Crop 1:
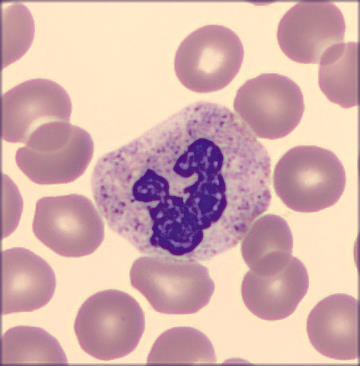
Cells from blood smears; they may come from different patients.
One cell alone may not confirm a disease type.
Neutrophil.
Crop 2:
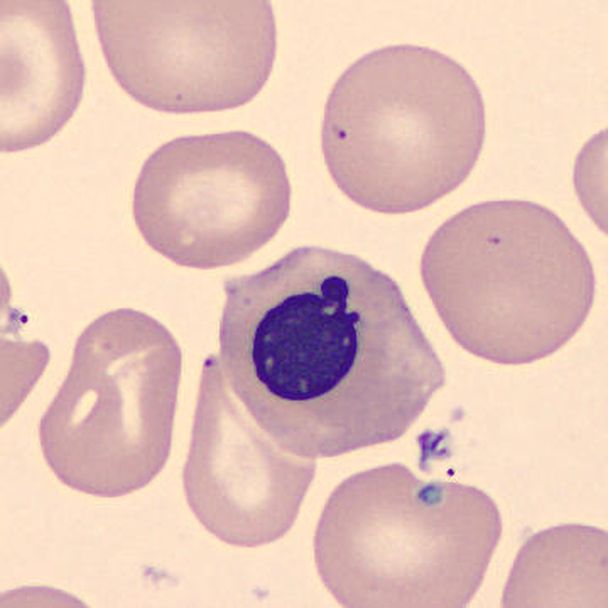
Erythroblast.
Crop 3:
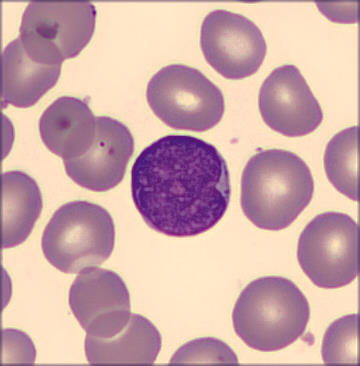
Follicular lymphoma cell.
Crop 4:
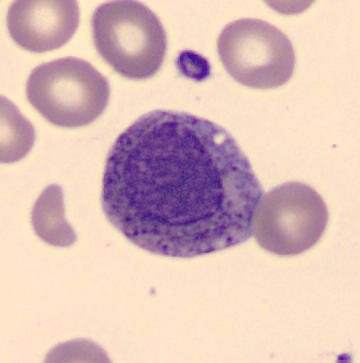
Myelocyte.